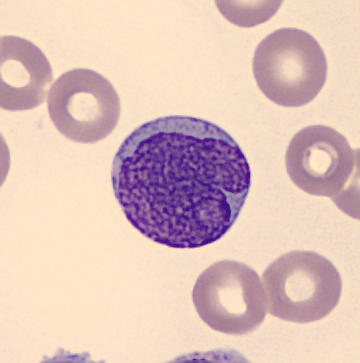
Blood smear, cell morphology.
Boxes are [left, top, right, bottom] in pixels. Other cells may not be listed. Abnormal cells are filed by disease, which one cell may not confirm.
Myeloblast: [109, 113, 253, 252]
Myeloblast: [135, 347, 274, 363]